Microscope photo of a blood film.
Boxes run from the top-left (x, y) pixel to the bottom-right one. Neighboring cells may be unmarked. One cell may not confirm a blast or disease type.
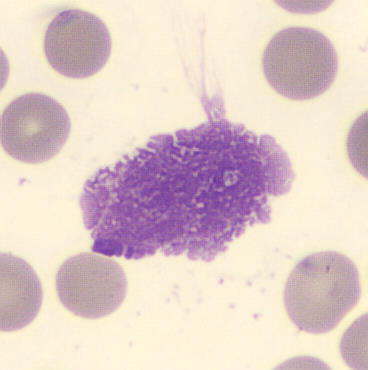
(76, 118) to (293, 263): lysed cell